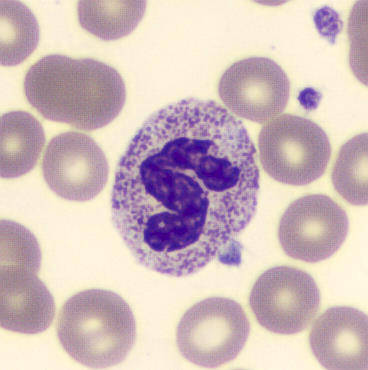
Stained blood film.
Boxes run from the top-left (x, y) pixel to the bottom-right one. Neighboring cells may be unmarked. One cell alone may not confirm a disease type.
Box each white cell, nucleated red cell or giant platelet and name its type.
Neutrophil: (108, 96) to (261, 279)